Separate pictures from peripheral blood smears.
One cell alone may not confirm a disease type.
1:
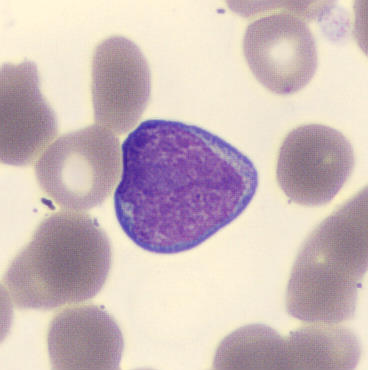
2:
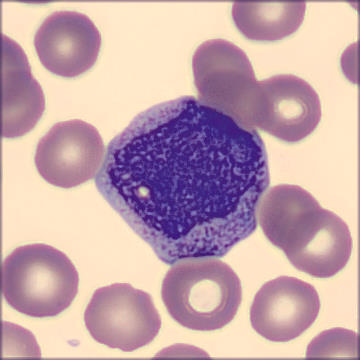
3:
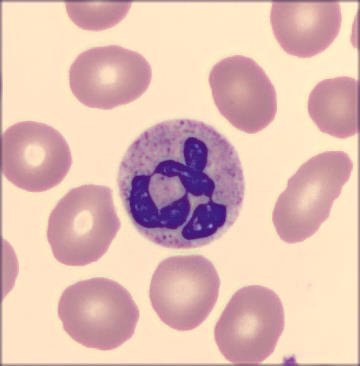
1: undifferentiated blast
2: acute promyelocytic leukemia (AML-M3) cell
3: neutrophil